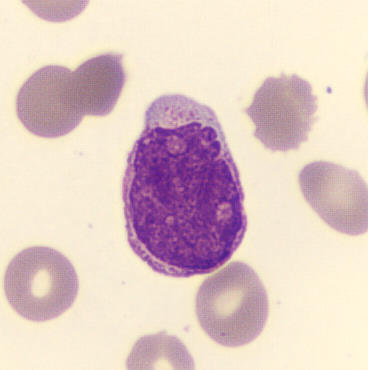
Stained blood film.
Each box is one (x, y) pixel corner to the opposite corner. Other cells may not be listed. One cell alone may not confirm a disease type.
Acute promyelocytic leukemia (AML-M3) cell: (119, 95) to (250, 278)